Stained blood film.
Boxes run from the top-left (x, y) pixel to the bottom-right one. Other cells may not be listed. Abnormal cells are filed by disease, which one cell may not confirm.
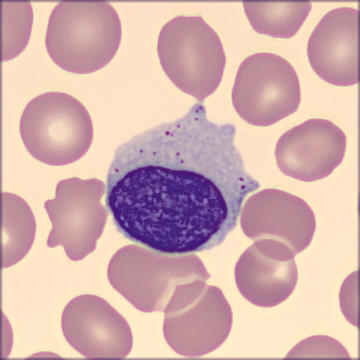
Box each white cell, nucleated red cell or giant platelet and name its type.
Large granular lymphocyte: (103, 107) to (248, 257)